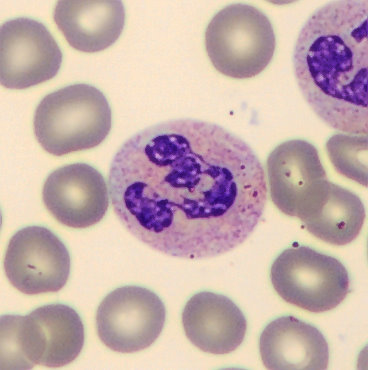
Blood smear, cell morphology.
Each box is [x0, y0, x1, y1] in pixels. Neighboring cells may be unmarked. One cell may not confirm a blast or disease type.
Neutrophil: [105, 117, 268, 262]